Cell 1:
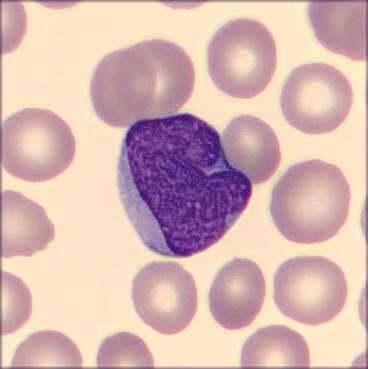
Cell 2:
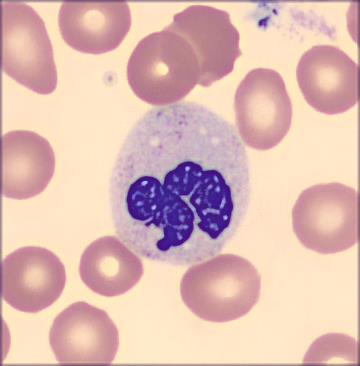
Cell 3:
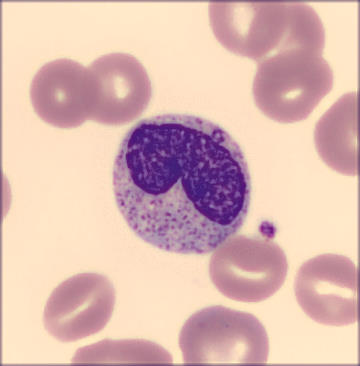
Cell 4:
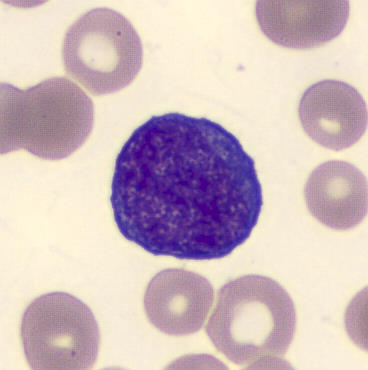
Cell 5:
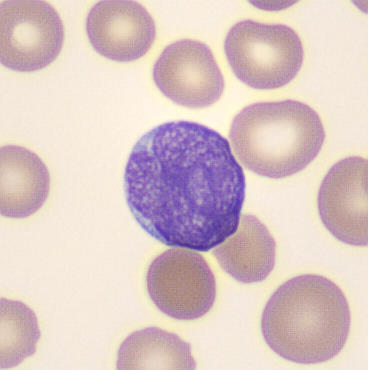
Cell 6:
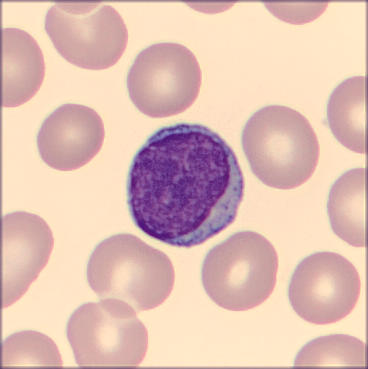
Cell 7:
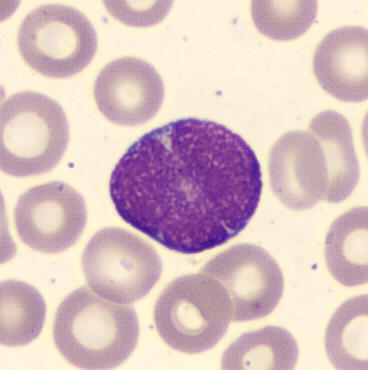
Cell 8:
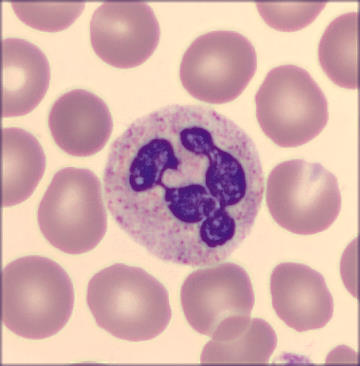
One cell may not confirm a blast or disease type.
Cells from blood smears; they may come from different patients.
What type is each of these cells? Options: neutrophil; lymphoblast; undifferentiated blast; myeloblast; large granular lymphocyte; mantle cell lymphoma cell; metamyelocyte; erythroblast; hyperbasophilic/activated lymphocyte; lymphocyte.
Cell 1: lymphoblast
Cell 2: neutrophil
Cell 3: metamyelocyte
Cell 4: hyperbasophilic/activated lymphocyte
Cell 5: undifferentiated blast
Cell 6: lymphocyte
Cell 7: mantle cell lymphoma cell
Cell 8: neutrophil